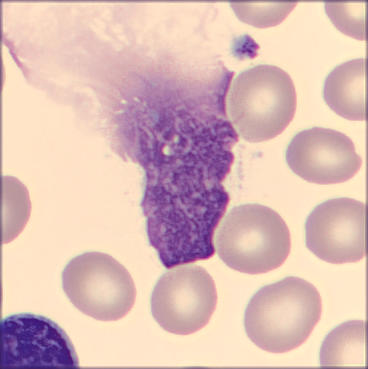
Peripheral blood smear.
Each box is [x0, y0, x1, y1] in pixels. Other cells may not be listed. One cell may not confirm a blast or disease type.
[98, 50, 238, 271]: lysed cell